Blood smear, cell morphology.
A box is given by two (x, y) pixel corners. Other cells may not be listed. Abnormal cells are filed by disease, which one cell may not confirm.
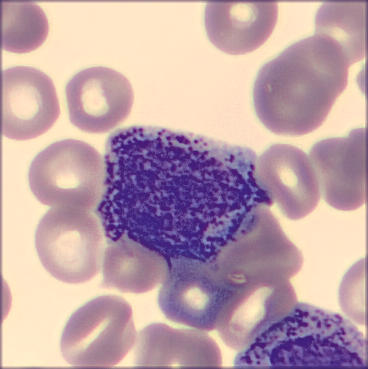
(97, 124)-(268, 279): myelocyte